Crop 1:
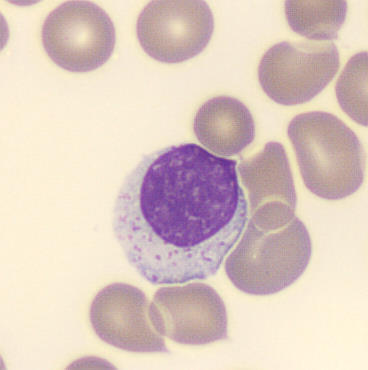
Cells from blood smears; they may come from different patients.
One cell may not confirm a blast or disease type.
Large granular lymphocyte.
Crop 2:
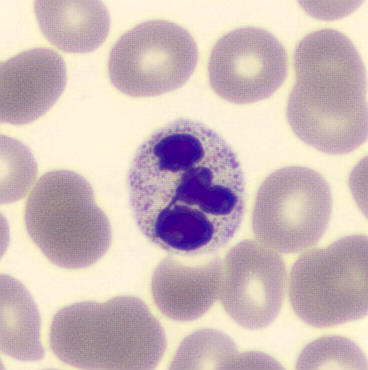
Neutrophil.
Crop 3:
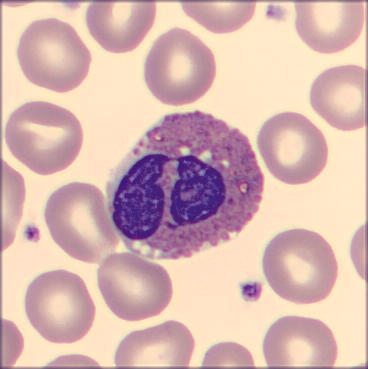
Eosinophil.
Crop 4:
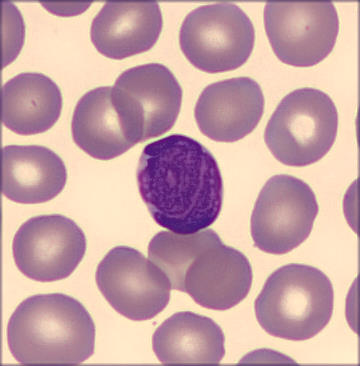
Follicular lymphoma cell.
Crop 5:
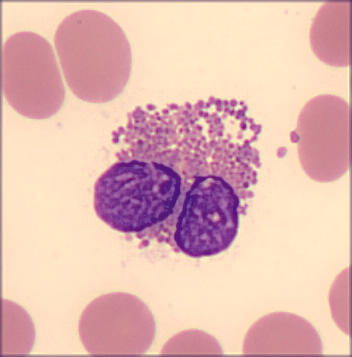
Eosinophil.
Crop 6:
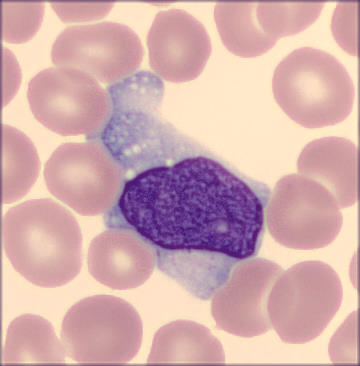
Hyperbasophilic/activated lymphocyte.